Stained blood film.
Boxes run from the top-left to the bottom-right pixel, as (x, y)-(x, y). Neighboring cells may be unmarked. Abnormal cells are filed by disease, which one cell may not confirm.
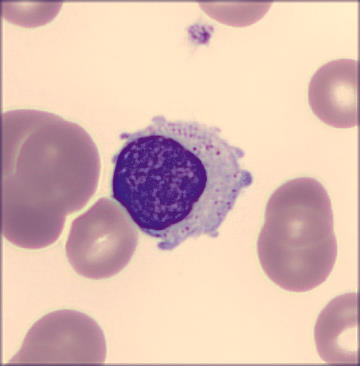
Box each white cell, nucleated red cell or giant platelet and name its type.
Large granular lymphocyte: (108, 116)-(244, 250)